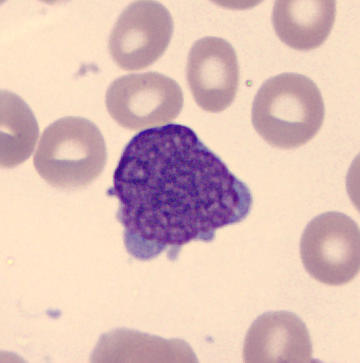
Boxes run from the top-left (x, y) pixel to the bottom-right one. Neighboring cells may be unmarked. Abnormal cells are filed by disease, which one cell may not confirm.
Peripheral blood smear.
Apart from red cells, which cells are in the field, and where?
Lymphoblast: (108, 120) to (250, 262)